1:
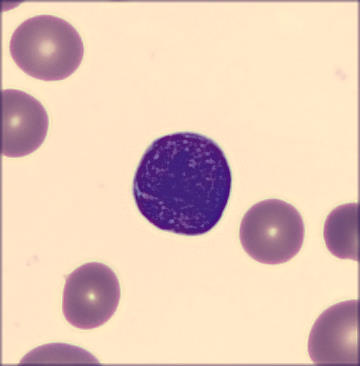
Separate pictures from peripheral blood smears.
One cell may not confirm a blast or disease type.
Follicular lymphoma cell.
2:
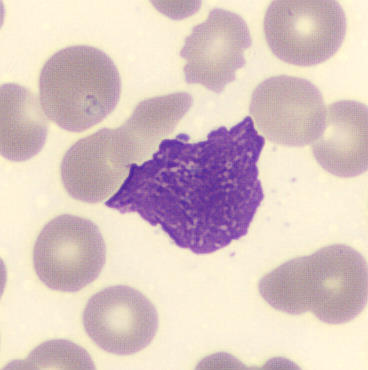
Lysed cell.
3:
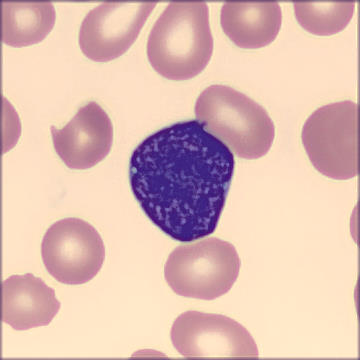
Undifferentiated blast.
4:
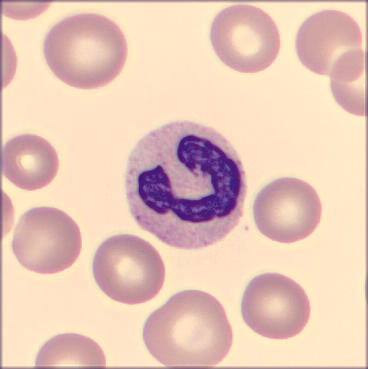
Neutrophil.